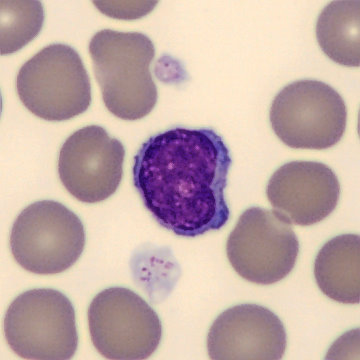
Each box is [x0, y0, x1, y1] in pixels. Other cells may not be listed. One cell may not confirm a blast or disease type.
Microscope photo of a blood film.
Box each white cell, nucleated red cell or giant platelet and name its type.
Follicular lymphoma cell: [130, 121, 235, 239]